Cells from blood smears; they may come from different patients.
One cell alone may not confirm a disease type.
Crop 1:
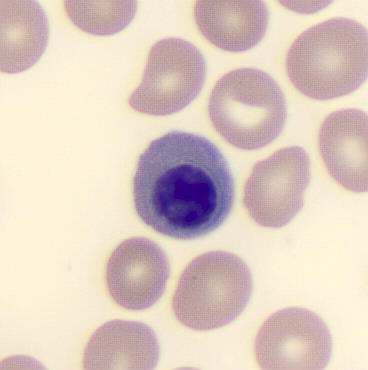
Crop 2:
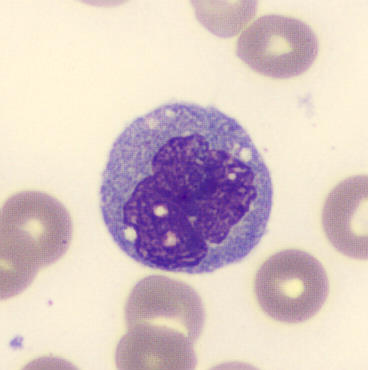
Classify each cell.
Crop 1: erythroblast
Crop 2: monocyte